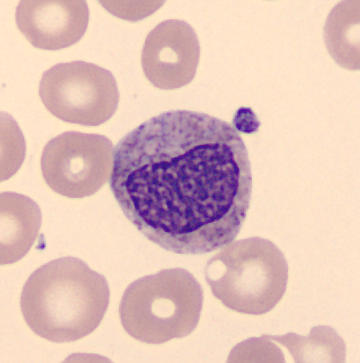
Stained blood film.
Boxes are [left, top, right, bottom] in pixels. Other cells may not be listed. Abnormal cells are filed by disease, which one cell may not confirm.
Myelocyte: [109, 108, 253, 257]